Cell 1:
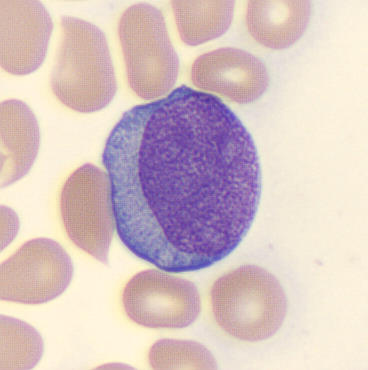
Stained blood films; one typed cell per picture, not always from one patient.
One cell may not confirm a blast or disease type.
Myeloblast.
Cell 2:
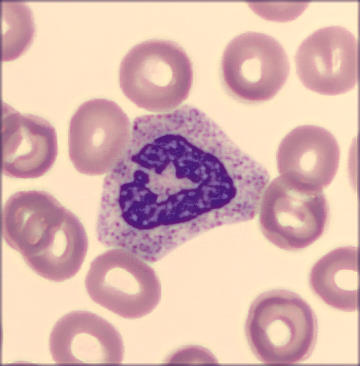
Neutrophil.
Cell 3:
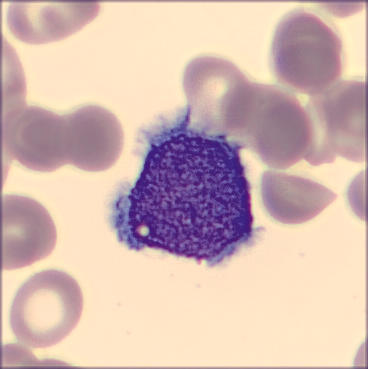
Acute promyelocytic leukemia (AML-M3) cell.
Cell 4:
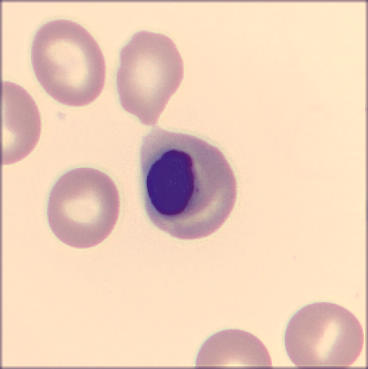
Erythroblast.
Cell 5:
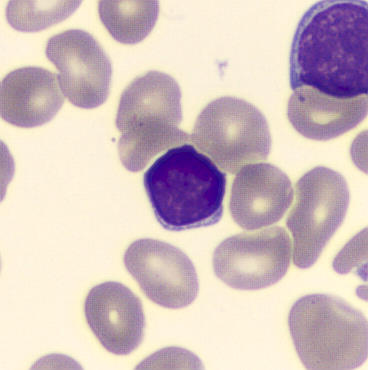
Chronic lymphocytic leukemia cell.
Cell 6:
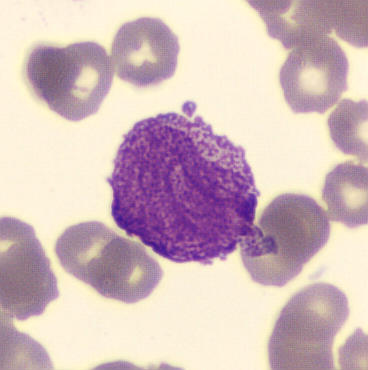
Acute promyelocytic leukemia (AML-M3) cell.